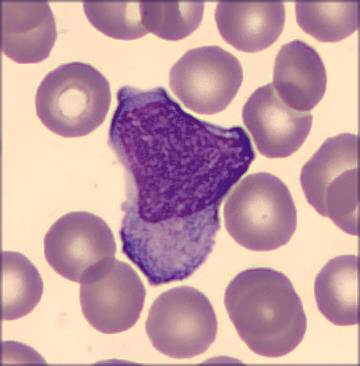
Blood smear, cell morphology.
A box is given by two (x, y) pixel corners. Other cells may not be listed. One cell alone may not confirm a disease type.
Hyperbasophilic/activated lymphocyte: (109, 84)-(252, 285)